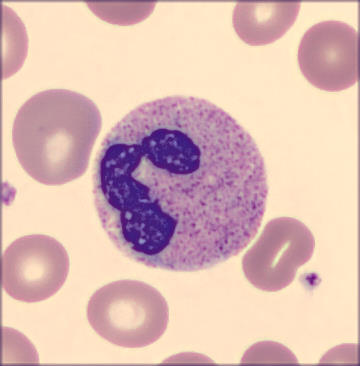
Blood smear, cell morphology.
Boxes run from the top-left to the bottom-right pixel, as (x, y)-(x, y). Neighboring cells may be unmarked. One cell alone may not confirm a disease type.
Neutrophil: (89, 94)-(269, 274)